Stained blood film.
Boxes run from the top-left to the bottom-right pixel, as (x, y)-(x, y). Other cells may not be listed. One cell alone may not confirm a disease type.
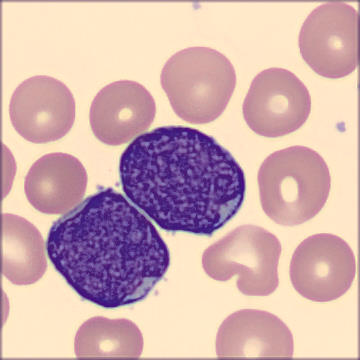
Undifferentiated blast: (47, 187)-(170, 309)
Undifferentiated blast: (118, 122)-(247, 236)